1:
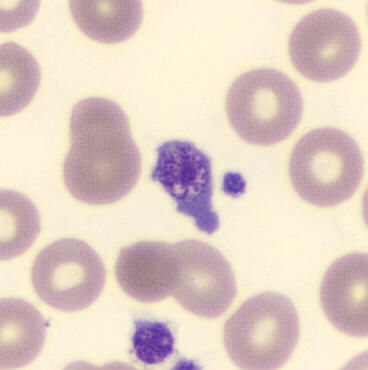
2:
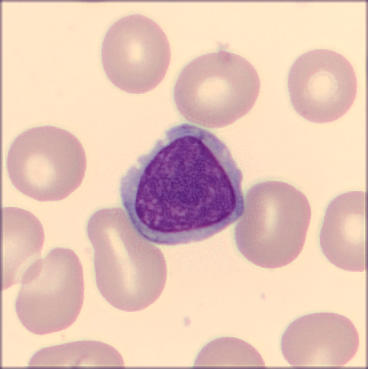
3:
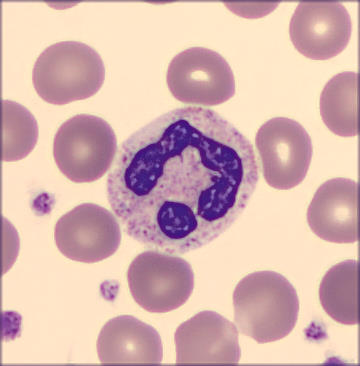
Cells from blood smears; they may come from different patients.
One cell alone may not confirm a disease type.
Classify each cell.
1: giant platelet
2: lymphocyte
3: neutrophil